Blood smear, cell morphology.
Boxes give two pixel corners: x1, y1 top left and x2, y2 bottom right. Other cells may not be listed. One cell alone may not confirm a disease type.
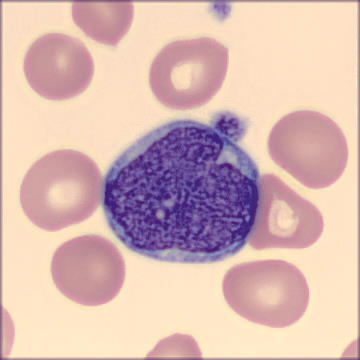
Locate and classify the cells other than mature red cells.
Undifferentiated blast: x1=101 y1=115 x2=264 y2=266